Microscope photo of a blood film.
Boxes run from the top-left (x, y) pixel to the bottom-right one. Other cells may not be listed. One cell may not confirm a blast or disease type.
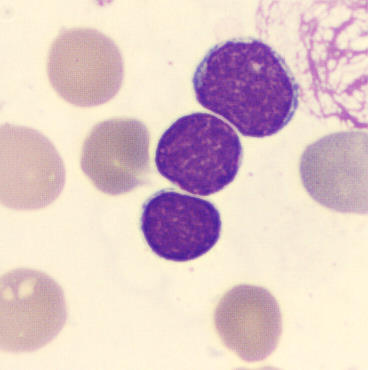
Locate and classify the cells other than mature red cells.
Follicular lymphoma cell: (137, 189) to (223, 262)
Follicular lymphoma cell: (153, 110) to (242, 195)
Follicular lymphoma cell: (192, 33) to (301, 139)
3 cells are marked: follicular lymphoma cell (3).